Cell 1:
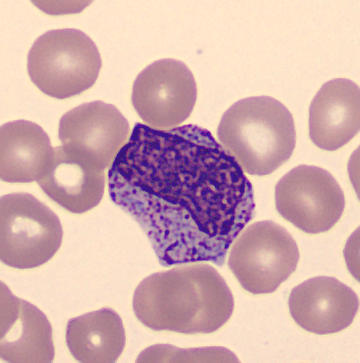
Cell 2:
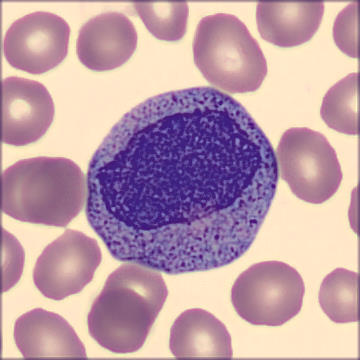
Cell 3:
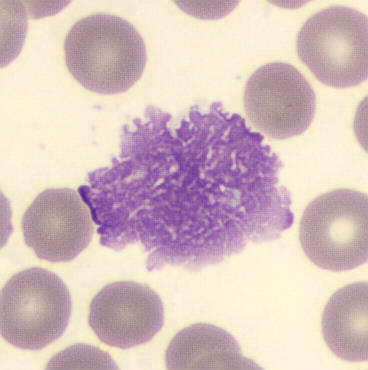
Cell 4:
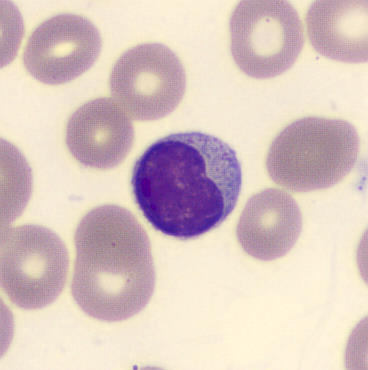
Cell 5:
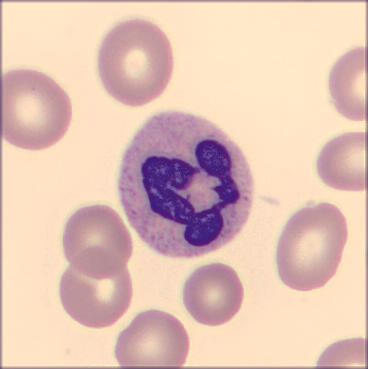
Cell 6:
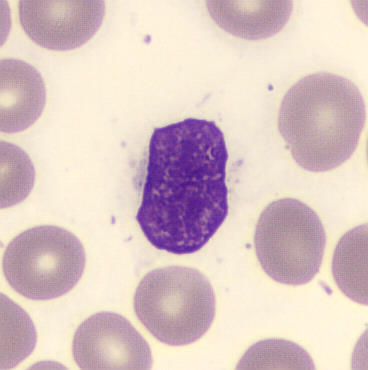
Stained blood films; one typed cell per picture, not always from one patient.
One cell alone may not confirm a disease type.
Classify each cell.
Cell 1: myelocyte
Cell 2: acute promyelocytic leukemia (AML-M3) cell
Cell 3: lysed cell
Cell 4: lymphocyte
Cell 5: neutrophil
Cell 6: lysed cell